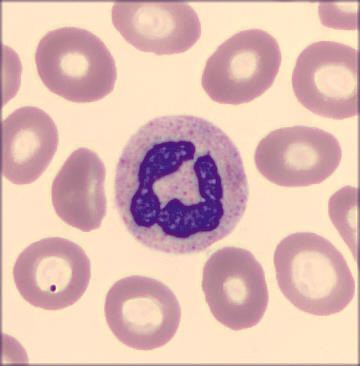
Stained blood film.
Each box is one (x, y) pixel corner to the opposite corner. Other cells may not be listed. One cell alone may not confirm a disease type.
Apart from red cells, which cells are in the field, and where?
Neutrophil: (112, 114) to (249, 257)